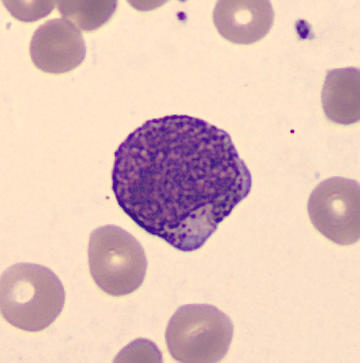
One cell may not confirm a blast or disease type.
Microscope photo of a blood film.
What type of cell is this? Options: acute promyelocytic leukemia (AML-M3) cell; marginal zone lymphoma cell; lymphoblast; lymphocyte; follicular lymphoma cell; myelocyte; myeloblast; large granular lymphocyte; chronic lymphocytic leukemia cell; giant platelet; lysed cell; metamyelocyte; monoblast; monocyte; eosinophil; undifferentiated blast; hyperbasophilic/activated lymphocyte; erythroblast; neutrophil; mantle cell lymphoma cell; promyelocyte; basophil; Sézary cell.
The cell is a myelocyte.